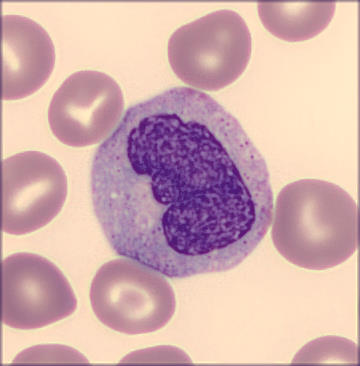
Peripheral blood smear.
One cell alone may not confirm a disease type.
The cell is a monocyte.